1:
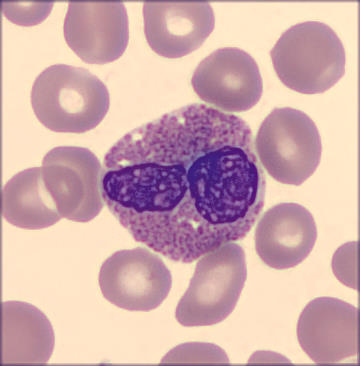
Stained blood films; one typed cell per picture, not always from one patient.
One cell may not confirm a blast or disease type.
Eosinophil.
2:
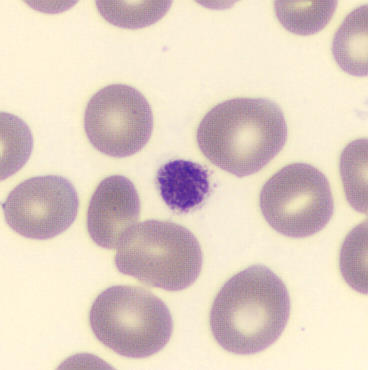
Giant platelet.